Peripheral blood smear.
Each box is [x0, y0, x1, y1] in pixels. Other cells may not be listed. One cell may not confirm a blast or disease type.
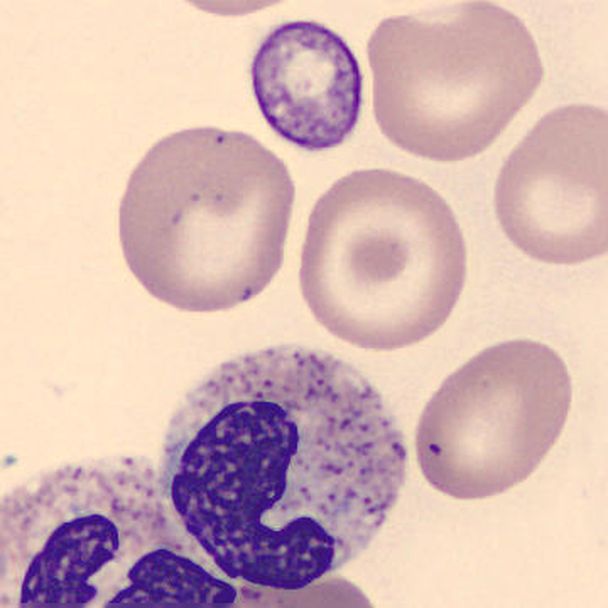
Giant platelet: [200, 13, 496, 241]